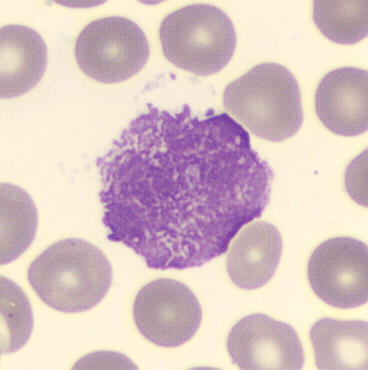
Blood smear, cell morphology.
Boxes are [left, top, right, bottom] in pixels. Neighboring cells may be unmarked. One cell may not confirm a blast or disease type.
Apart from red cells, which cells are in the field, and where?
Lysed cell: [95, 104, 274, 272]